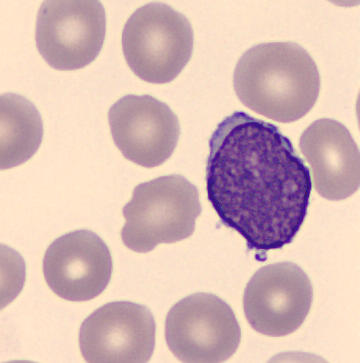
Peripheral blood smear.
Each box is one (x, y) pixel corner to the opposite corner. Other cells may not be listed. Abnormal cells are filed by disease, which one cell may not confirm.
(201, 109) to (312, 252): mantle cell lymphoma cell